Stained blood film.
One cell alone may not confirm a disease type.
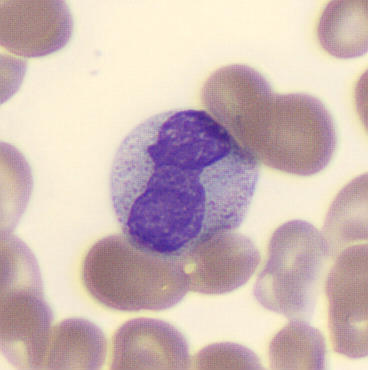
Metamyelocyte.